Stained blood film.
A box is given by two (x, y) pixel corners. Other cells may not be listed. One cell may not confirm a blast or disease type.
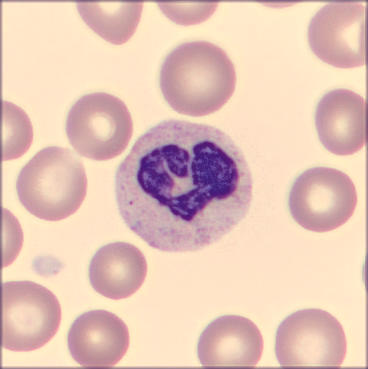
(113, 117)-(252, 254): neutrophil